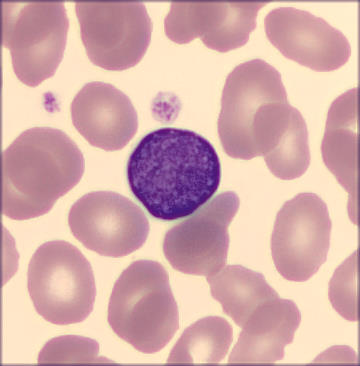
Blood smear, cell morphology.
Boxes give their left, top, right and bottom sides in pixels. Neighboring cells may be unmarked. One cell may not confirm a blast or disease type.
Lymphoblast: left=124, top=124, right=221, bottom=219